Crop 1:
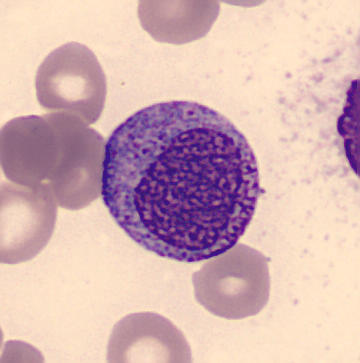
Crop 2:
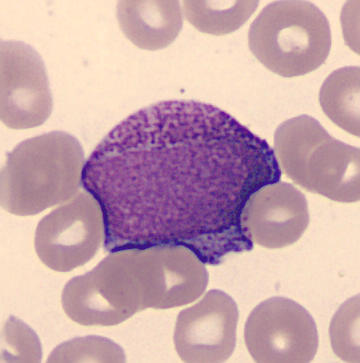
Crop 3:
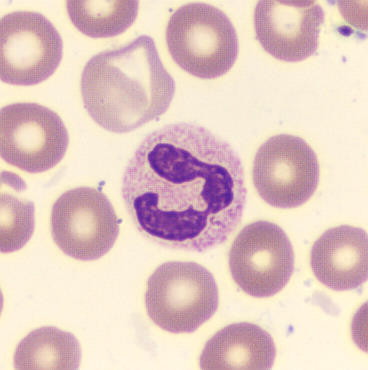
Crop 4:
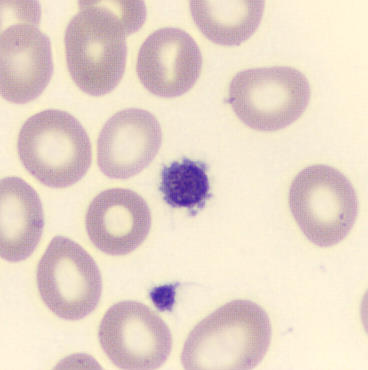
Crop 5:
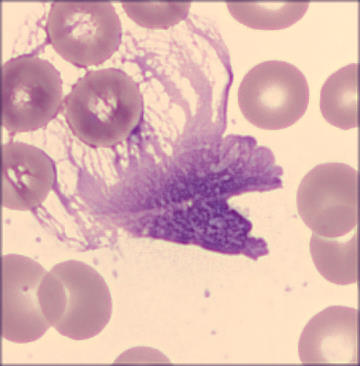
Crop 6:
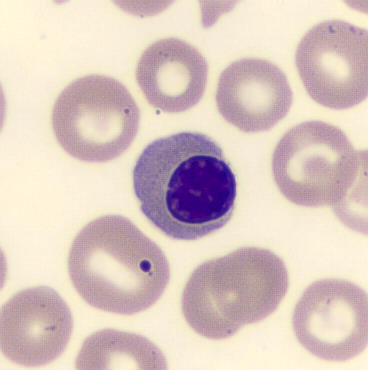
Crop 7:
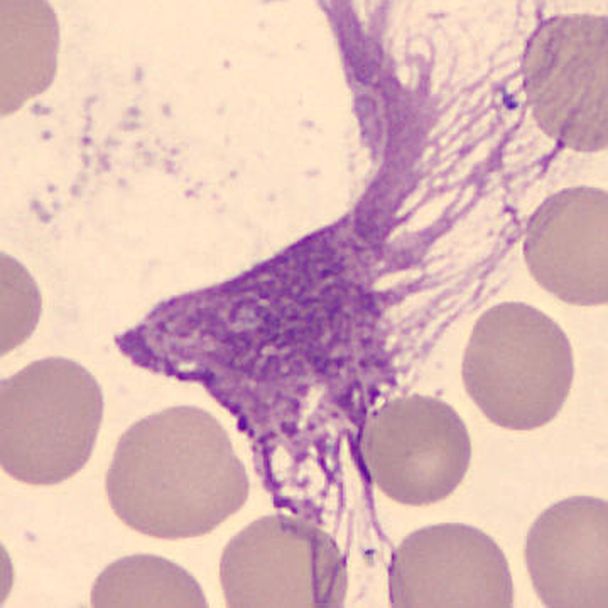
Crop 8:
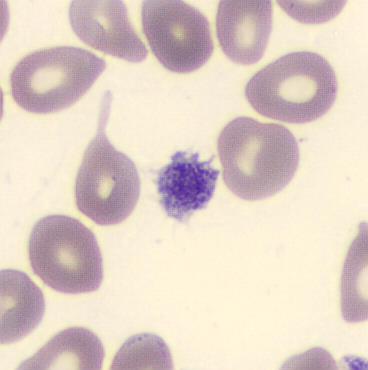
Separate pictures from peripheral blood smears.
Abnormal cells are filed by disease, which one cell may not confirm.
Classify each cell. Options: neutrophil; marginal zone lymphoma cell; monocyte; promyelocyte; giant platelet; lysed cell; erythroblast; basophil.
Crop 1: promyelocyte
Crop 2: promyelocyte
Crop 3: neutrophil
Crop 4: giant platelet
Crop 5: lysed cell
Crop 6: erythroblast
Crop 7: lysed cell
Crop 8: giant platelet